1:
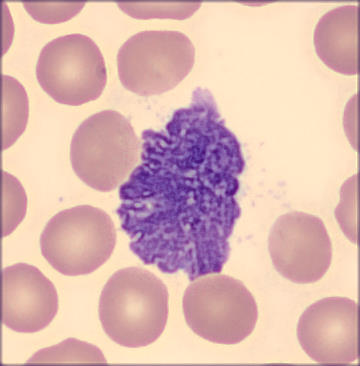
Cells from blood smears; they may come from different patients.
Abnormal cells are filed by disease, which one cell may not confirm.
Lysed cell.
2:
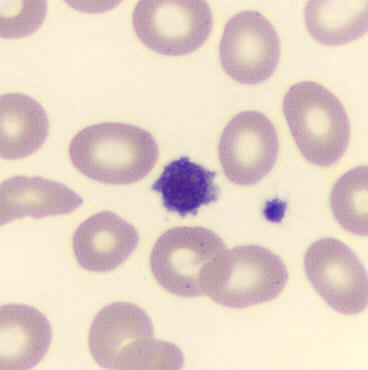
Giant platelet.
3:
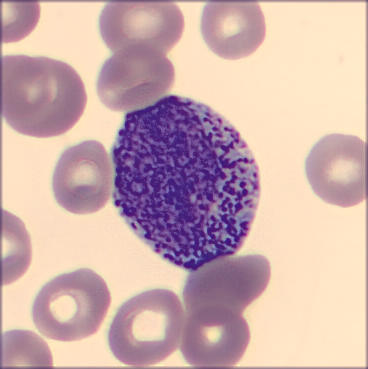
Promyelocyte.
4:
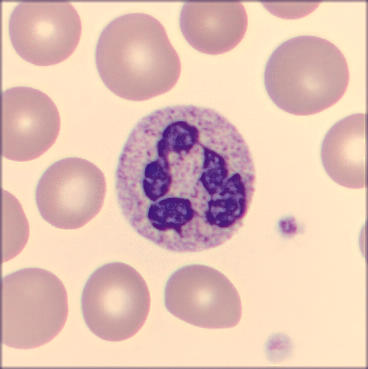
Neutrophil.